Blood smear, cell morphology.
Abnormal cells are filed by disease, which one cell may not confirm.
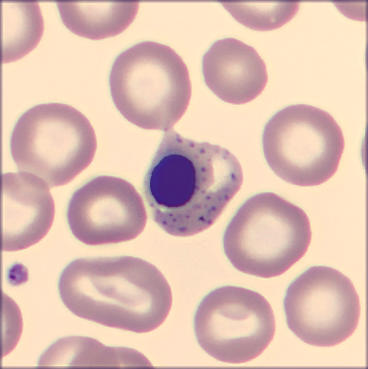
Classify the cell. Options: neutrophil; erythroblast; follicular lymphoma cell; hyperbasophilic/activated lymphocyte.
Erythroblast.